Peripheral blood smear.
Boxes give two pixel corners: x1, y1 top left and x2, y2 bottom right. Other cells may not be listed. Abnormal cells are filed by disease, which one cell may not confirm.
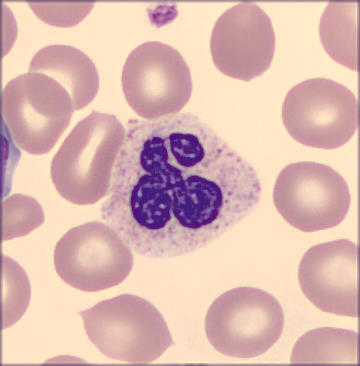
Neutrophil: x1=101 y1=113 x2=259 y2=260